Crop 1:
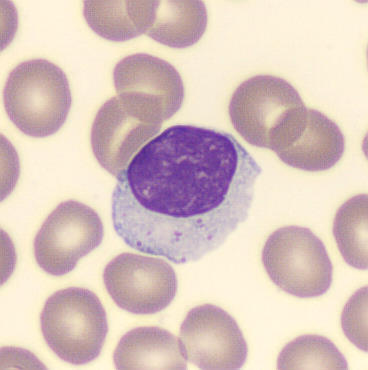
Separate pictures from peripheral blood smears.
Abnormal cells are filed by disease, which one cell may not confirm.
Large granular lymphocyte.
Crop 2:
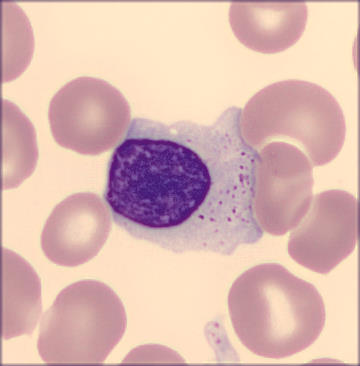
Large granular lymphocyte.
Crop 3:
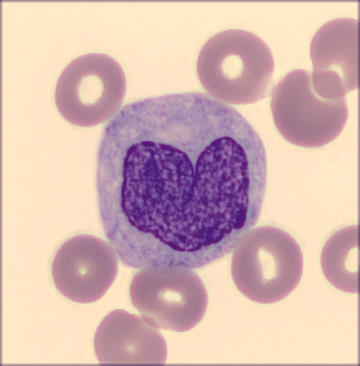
Monocyte.